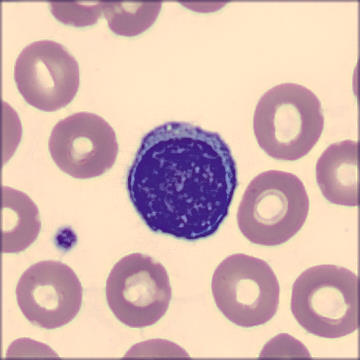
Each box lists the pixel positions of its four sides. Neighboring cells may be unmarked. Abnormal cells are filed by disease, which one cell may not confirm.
Peripheral blood smear.
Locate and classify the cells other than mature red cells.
Lymphocyte: left=125, top=119, right=238, bottom=242